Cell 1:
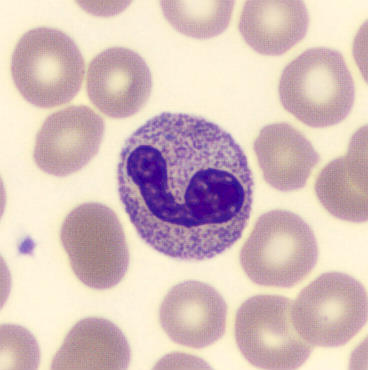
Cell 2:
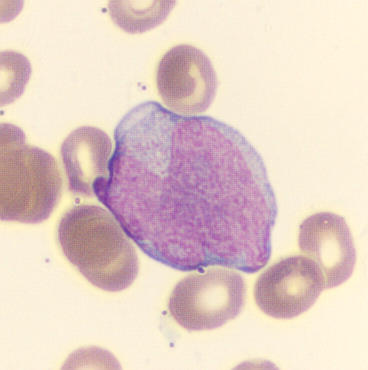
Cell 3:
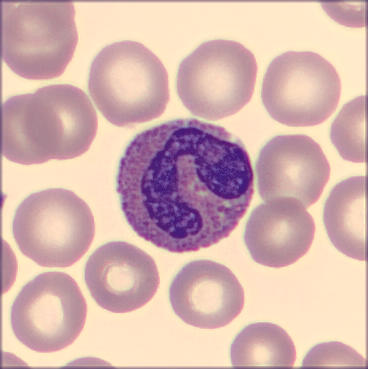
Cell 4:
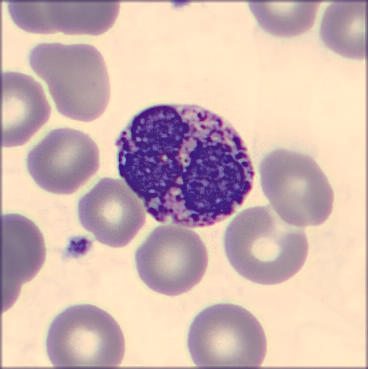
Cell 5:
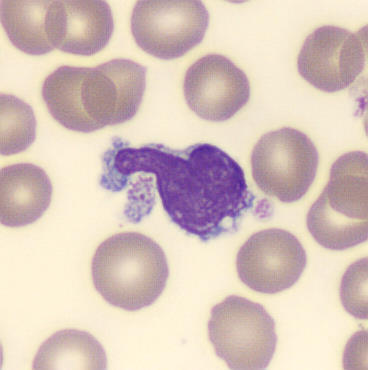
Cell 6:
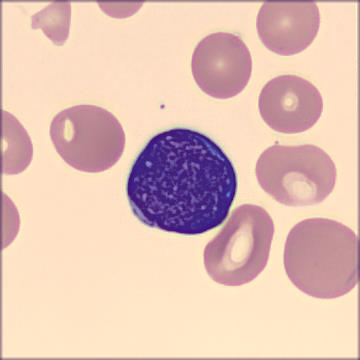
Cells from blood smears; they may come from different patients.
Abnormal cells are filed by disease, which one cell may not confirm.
Cell 1: neutrophil
Cell 2: acute promyelocytic leukemia (AML-M3) cell
Cell 3: eosinophil
Cell 4: basophil
Cell 5: large granular lymphocyte
Cell 6: lymphoblast